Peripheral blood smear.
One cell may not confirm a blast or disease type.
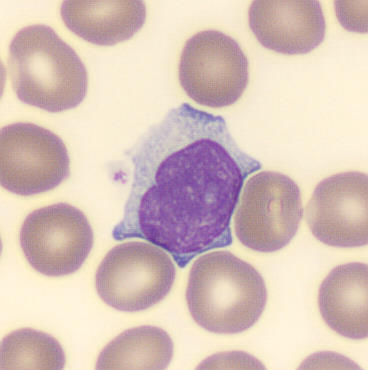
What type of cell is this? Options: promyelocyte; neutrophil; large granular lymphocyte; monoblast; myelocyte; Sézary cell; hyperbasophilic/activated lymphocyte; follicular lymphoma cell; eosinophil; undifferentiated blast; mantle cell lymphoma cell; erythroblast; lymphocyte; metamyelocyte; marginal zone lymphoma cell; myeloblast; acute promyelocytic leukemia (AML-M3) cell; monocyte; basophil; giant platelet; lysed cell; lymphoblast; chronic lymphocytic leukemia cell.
This is a hyperbasophilic/activated lymphocyte.